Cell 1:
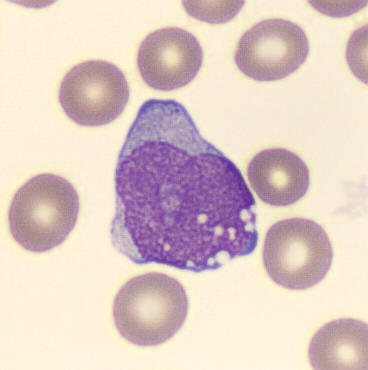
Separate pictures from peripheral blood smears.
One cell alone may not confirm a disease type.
Undifferentiated blast.
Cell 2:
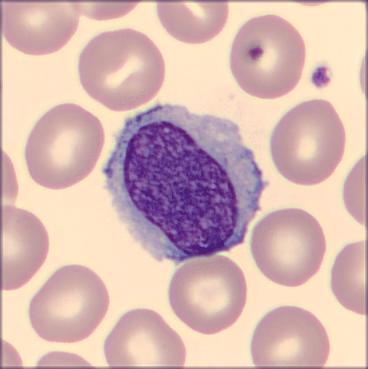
Marginal zone lymphoma cell.
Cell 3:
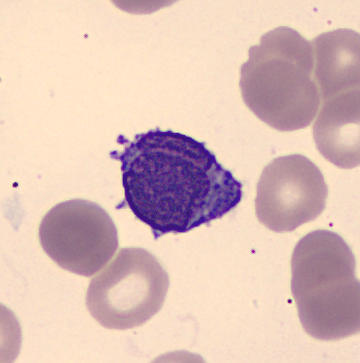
Acute promyelocytic leukemia (AML-M3) cell.
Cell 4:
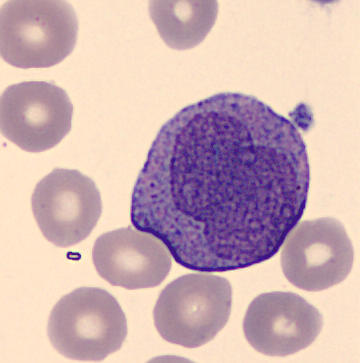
Acute promyelocytic leukemia (AML-M3) cell.
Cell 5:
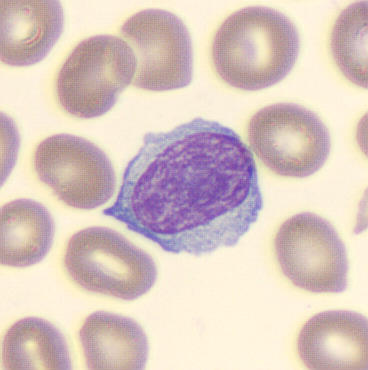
Chronic lymphocytic leukemia cell.
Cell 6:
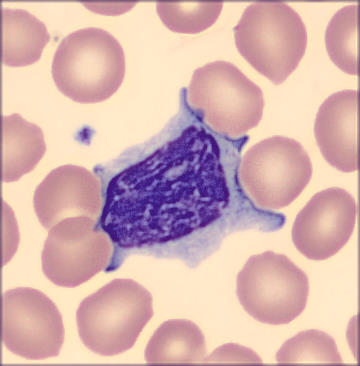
Marginal zone lymphoma cell.
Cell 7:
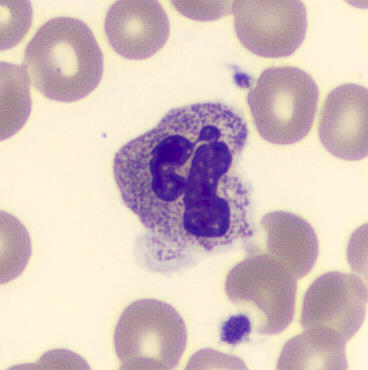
Neutrophil.
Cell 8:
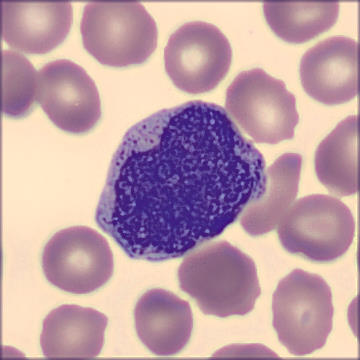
Acute promyelocytic leukemia (AML-M3) cell.